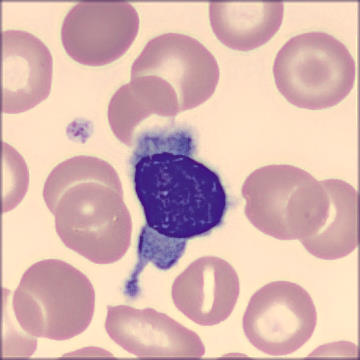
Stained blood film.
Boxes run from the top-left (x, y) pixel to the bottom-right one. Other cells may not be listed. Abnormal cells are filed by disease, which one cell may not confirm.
(128, 122) to (228, 268): large granular lymphocyte